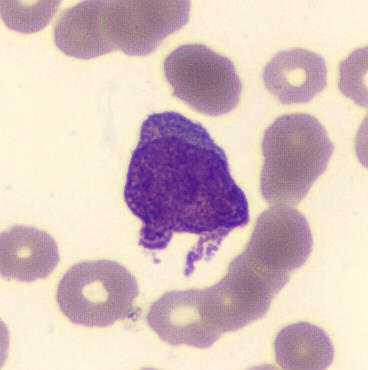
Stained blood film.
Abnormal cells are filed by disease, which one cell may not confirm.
Classified as an acute promyelocytic leukemia (AML-M3) cell.